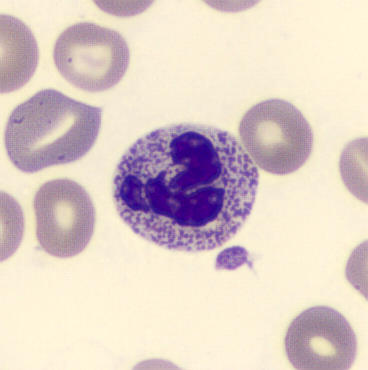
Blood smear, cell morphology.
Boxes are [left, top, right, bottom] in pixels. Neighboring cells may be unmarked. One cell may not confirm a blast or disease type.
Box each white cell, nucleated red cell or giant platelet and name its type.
Neutrophil: [109, 119, 261, 255]